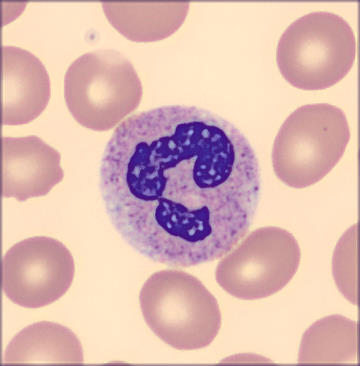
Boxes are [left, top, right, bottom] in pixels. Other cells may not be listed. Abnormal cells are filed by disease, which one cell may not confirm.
Microscope photo of a blood film.
Neutrophil: [96, 102, 260, 267]